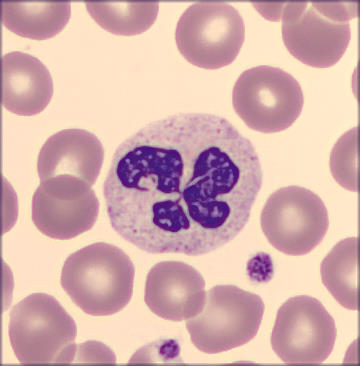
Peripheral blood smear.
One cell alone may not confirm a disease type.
Cell type: neutrophil.